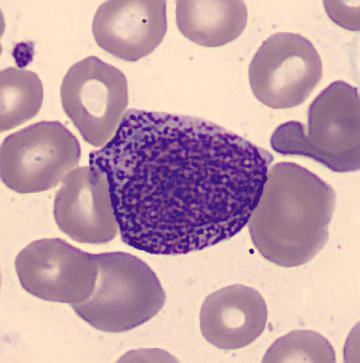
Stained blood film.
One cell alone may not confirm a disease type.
Classified as a promyelocyte.